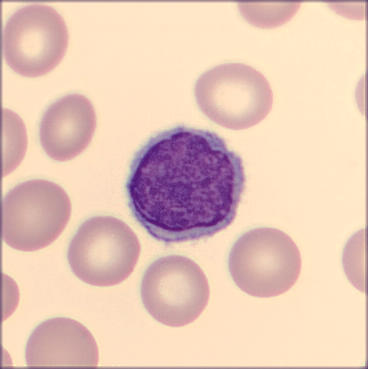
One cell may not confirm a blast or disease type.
Microscope photo of a blood film.
The cell is a marginal zone lymphoma cell.